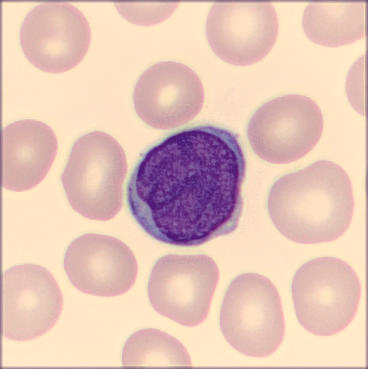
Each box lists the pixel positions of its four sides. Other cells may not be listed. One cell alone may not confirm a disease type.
Peripheral blood smear.
Sézary cell: left=125, top=123, right=247, bottom=248